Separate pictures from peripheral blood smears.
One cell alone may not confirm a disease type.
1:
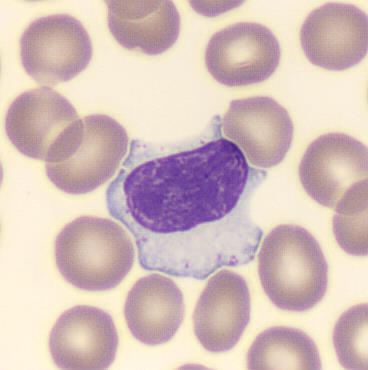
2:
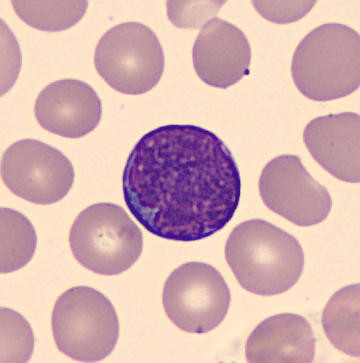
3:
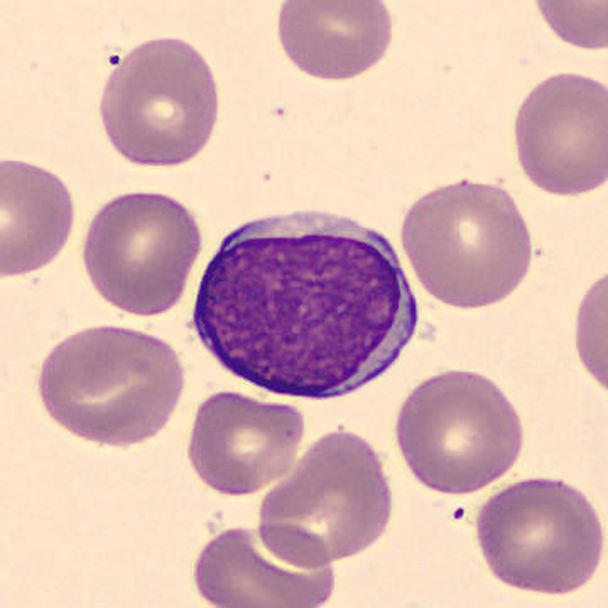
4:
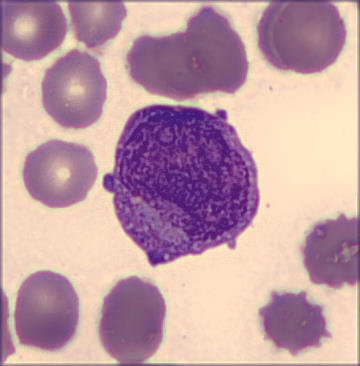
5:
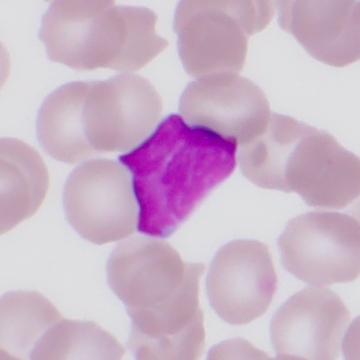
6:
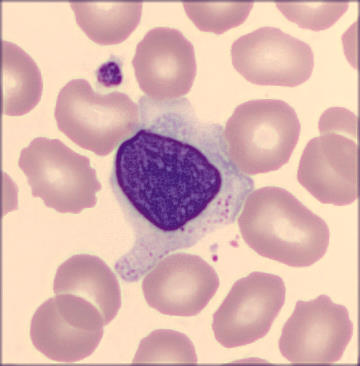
1: large granular lymphocyte
2: lymphoblast
3: marginal zone lymphoma cell
4: acute promyelocytic leukemia (AML-M3) cell
5: follicular lymphoma cell
6: large granular lymphocyte